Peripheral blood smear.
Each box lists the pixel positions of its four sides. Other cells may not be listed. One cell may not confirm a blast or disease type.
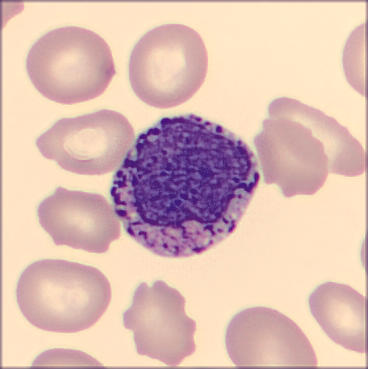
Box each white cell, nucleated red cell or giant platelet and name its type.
Basophil: left=109, top=112, right=260, bottom=260